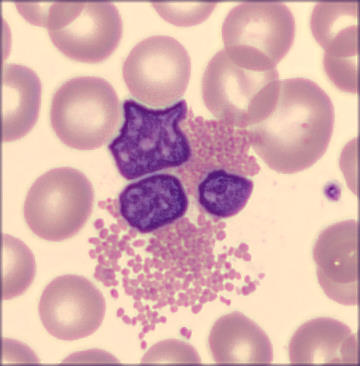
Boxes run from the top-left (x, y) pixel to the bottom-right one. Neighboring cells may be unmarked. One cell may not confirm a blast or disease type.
Peripheral blood smear.
Lysed cell: (88, 97) to (257, 352)